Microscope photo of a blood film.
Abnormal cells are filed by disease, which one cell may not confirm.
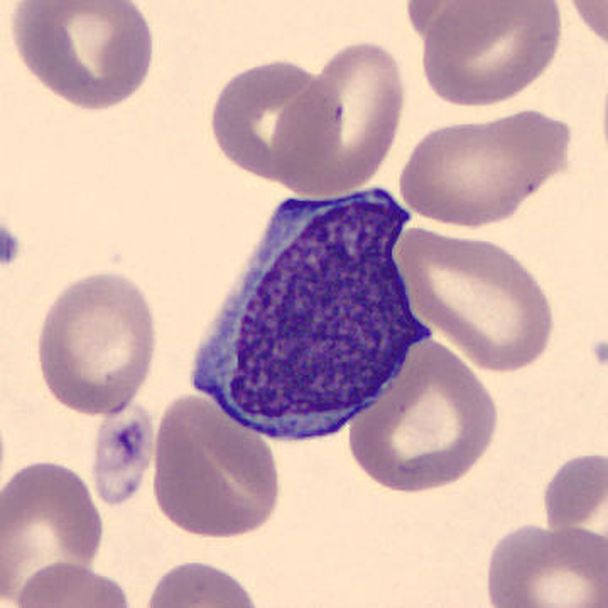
The cell is a myeloblast.